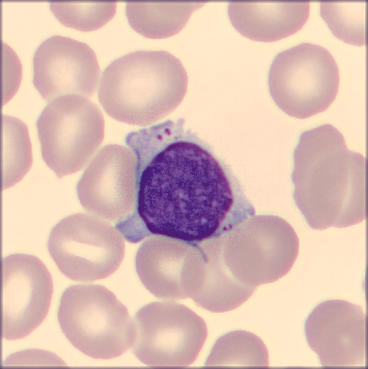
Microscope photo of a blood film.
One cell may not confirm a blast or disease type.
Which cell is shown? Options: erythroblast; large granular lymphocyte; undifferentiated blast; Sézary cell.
The cell is a large granular lymphocyte.